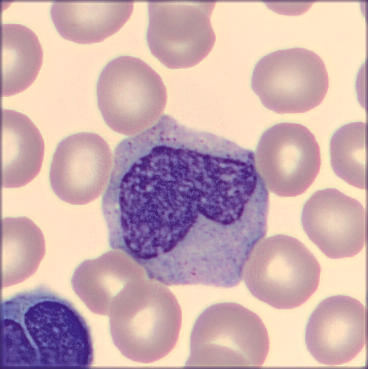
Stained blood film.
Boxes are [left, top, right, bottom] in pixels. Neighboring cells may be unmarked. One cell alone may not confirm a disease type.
Monocyte: [101, 114, 269, 290]